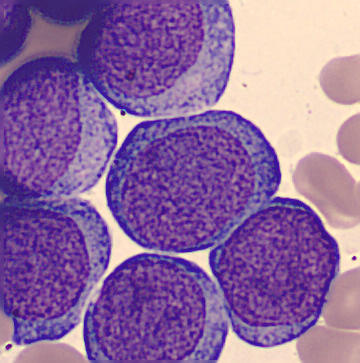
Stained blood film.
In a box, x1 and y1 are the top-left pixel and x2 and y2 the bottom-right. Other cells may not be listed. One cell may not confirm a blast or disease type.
6 cells are marked: monoblast (6).
Monoblast: x1=0 y1=60 x2=99 y2=173
Monoblast: x1=5 y1=181 x2=93 y2=332
Monoblast: x1=79 y1=0 x2=236 y2=121
Monoblast: x1=95 y1=266 x2=244 y2=363
Monoblast: x1=108 y1=109 x2=277 y2=256
Monoblast: x1=206 y1=193 x2=329 y2=340